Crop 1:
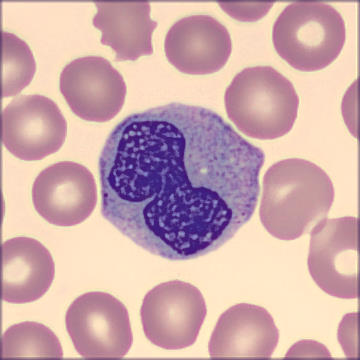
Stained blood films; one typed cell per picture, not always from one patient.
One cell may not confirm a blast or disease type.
Monocyte.
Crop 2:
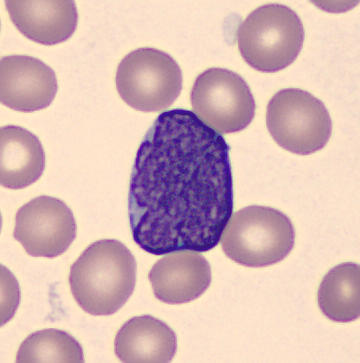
Lymphoblast.
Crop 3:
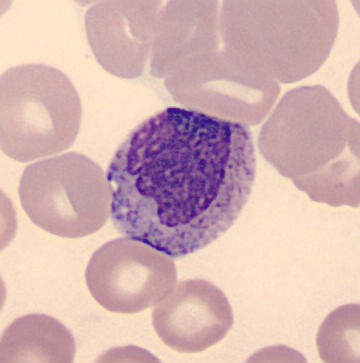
Myelocyte.